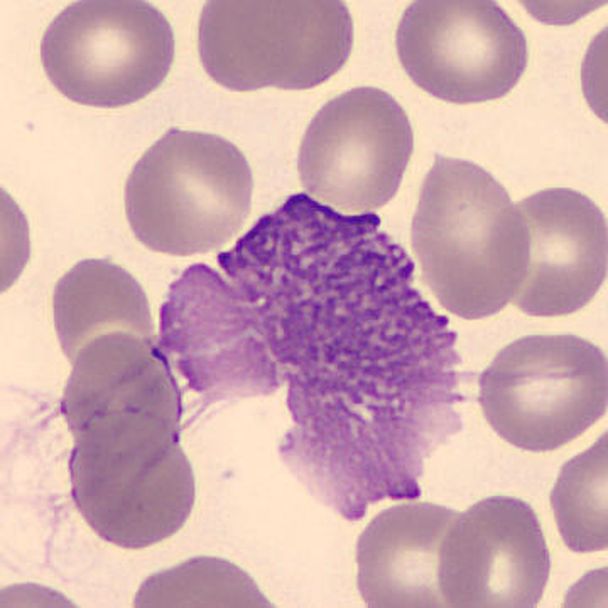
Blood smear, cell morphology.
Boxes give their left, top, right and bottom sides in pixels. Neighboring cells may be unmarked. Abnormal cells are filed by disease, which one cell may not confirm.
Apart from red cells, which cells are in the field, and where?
Lysed cell: left=164, top=192, right=461, bottom=521